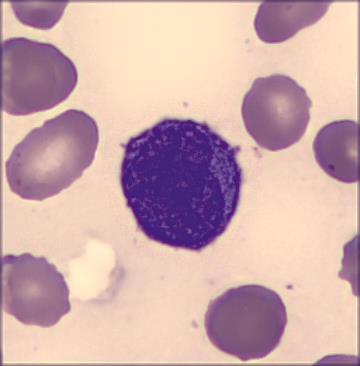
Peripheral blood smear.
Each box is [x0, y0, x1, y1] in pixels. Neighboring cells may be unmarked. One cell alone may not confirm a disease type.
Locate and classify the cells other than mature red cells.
Acute promyelocytic leukemia (AML-M3) cell: [117, 115, 244, 252]